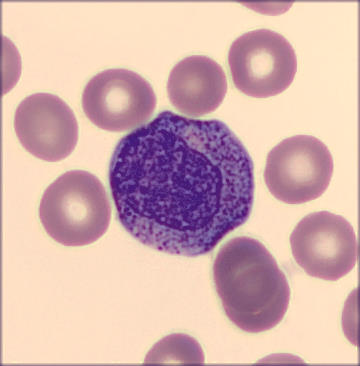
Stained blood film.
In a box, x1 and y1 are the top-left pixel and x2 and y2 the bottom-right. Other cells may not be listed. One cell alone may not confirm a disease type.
Promyelocyte: x1=108 y1=110 x2=258 y2=258